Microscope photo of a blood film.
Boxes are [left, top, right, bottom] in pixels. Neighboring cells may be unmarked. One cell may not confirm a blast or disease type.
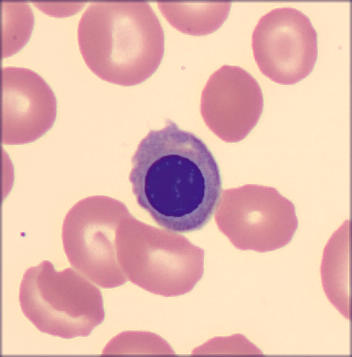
[129, 123, 222, 233]: erythroblast